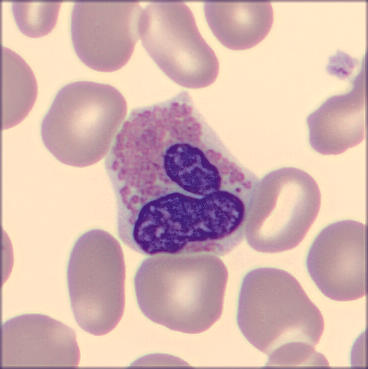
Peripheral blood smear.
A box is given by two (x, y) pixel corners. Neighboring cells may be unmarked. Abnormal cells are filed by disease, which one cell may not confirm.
(105, 97)-(252, 259): eosinophil